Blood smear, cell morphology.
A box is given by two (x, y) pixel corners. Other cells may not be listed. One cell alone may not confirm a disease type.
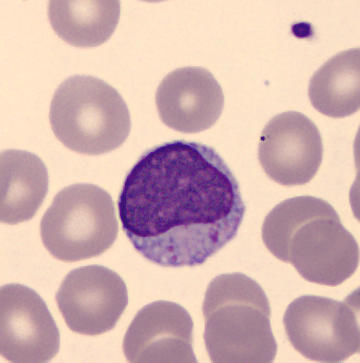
Large granular lymphocyte: (116, 138)-(247, 271)